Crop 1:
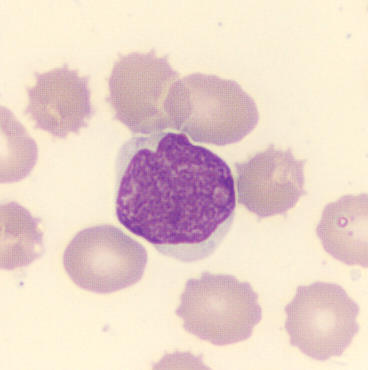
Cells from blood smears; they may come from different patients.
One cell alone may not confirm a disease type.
Undifferentiated blast.
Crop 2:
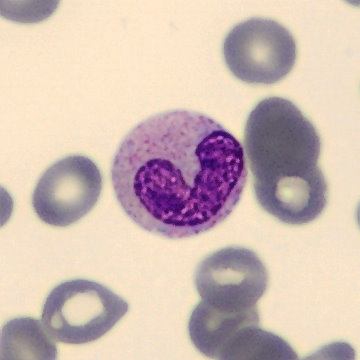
Neutrophil.
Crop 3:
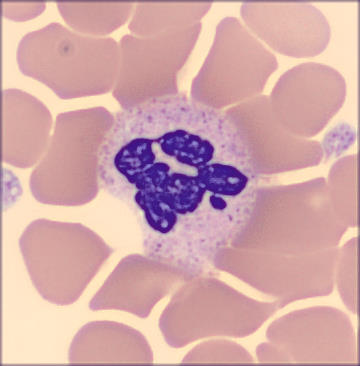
Neutrophil.
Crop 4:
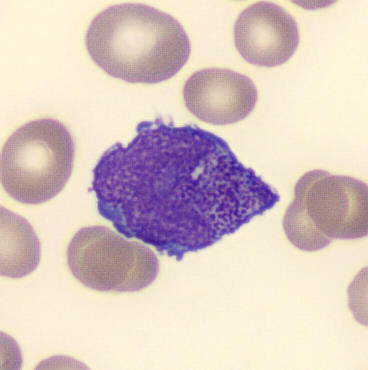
Acute promyelocytic leukemia (AML-M3) cell.
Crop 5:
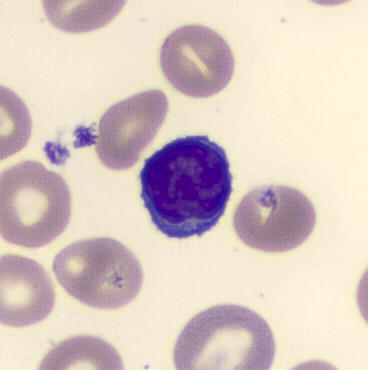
Lymphocyte.
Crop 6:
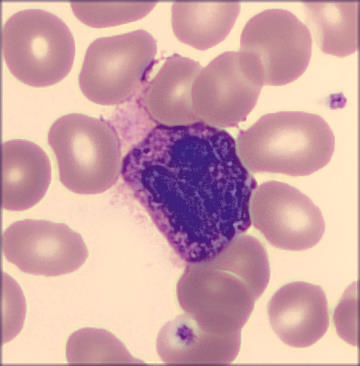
Basophil.